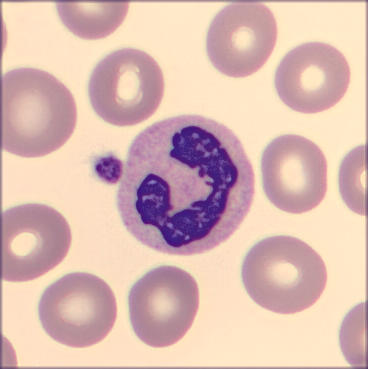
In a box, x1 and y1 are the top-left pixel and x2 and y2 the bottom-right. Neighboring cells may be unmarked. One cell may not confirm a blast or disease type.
Peripheral blood smear.
Neutrophil: x1=116 y1=114 x2=255 y2=259